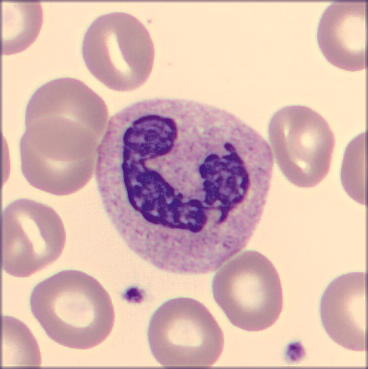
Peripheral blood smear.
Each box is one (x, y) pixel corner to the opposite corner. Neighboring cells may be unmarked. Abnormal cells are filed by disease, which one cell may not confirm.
Neutrophil: (92, 96) to (275, 276)